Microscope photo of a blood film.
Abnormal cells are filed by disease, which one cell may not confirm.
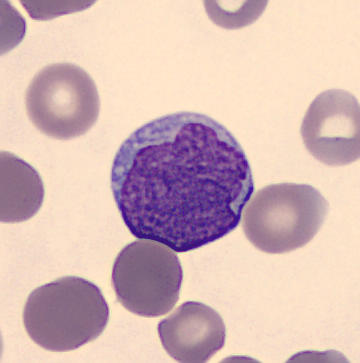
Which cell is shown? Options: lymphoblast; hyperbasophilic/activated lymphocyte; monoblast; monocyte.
This is a lymphoblast.